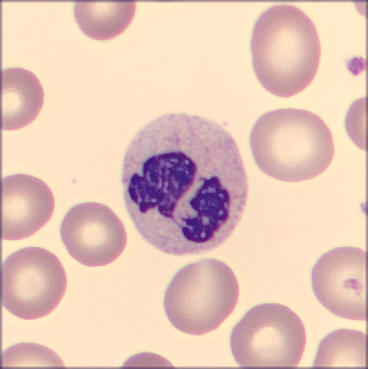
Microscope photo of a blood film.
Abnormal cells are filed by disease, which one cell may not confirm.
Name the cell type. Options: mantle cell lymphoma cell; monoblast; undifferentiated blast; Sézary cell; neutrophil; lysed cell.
Neutrophil.